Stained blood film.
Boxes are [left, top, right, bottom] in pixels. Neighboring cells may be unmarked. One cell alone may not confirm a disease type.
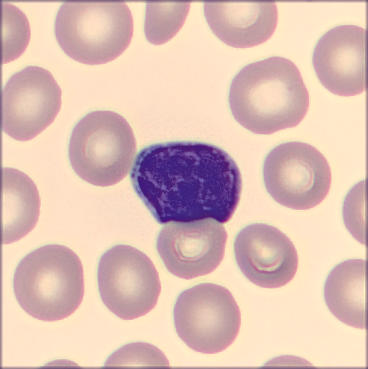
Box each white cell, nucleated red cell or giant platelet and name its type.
Chronic lymphocytic leukemia cell: [128, 137, 242, 226]